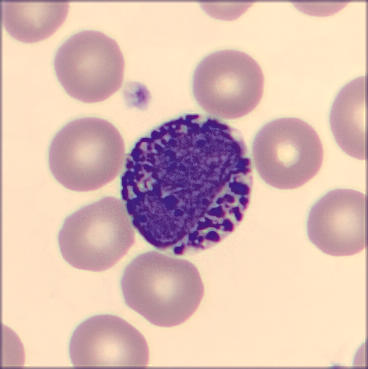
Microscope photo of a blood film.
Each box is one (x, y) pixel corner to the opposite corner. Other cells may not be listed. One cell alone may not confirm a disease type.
Basophil: (119, 110) to (254, 255)